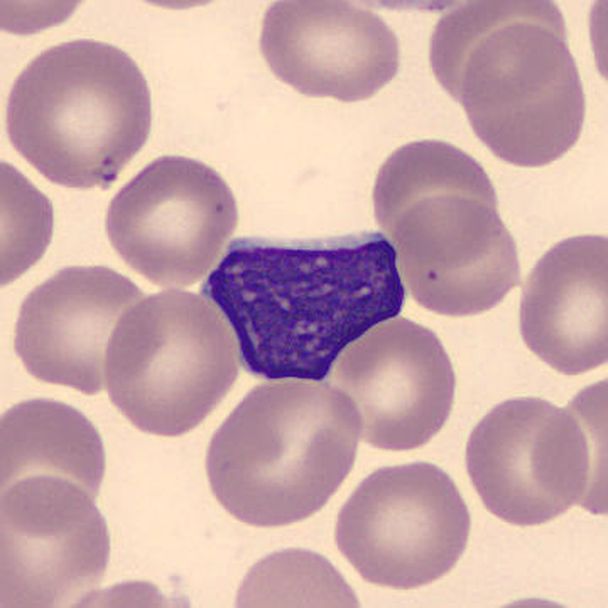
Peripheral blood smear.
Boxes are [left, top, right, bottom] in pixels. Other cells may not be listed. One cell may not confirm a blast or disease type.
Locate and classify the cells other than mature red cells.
Chronic lymphocytic leukemia cell: [205, 229, 406, 381]